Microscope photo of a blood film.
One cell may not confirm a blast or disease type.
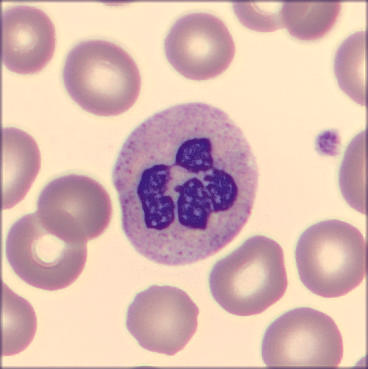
Neutrophil.